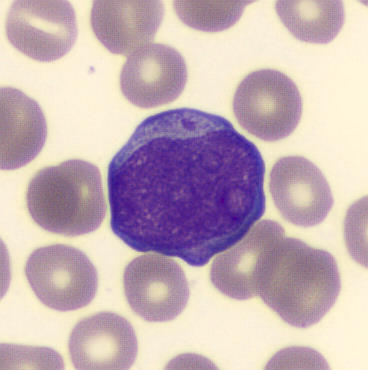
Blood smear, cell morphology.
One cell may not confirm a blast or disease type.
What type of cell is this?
The cell is an undifferentiated blast.